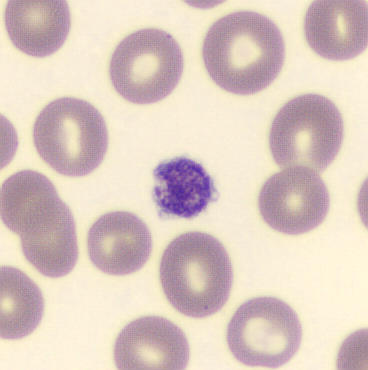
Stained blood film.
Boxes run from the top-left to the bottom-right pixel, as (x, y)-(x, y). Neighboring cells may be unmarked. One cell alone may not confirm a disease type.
(144, 149)-(221, 221): giant platelet